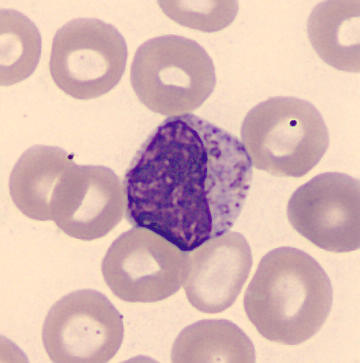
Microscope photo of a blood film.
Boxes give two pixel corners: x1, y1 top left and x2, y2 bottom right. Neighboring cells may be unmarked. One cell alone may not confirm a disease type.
x1=122 y1=112 x2=253 y2=258: myelocyte